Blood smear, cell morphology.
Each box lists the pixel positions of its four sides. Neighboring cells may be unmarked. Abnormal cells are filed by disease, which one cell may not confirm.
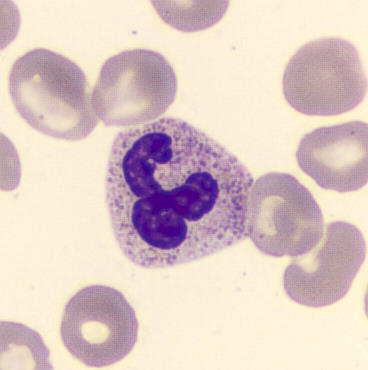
Neutrophil: left=102, top=116, right=254, bottom=271